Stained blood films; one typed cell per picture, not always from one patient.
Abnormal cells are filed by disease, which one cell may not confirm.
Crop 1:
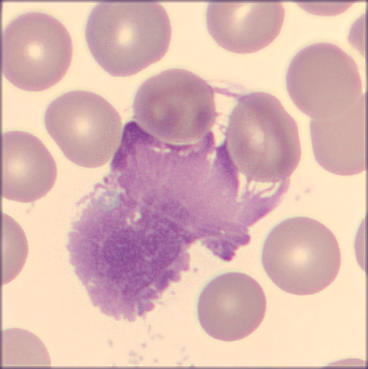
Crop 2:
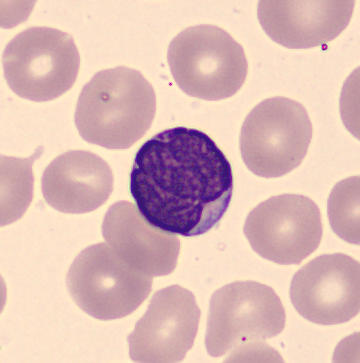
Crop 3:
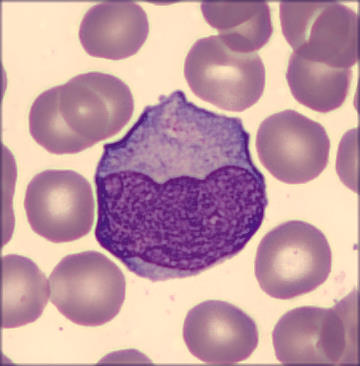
Crop 1: lysed cell
Crop 2: follicular lymphoma cell
Crop 3: hyperbasophilic/activated lymphocyte